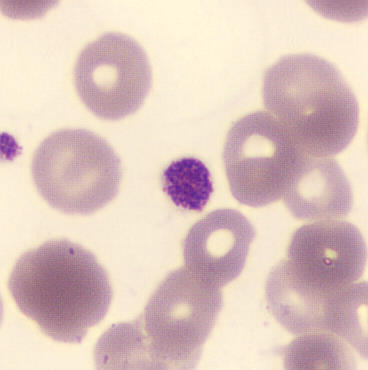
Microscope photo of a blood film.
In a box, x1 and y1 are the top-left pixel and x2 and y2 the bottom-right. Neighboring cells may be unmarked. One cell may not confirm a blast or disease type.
Giant platelet: x1=153 y1=149 x2=221 y2=212